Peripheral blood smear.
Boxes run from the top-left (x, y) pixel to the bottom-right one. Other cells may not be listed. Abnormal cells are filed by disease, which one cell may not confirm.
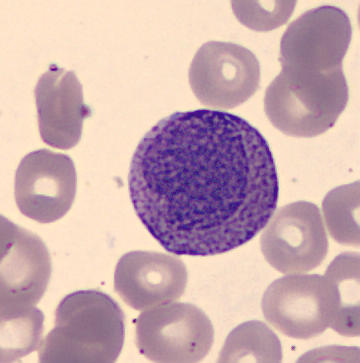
(125, 107) to (280, 258): acute promyelocytic leukemia (AML-M3) cell